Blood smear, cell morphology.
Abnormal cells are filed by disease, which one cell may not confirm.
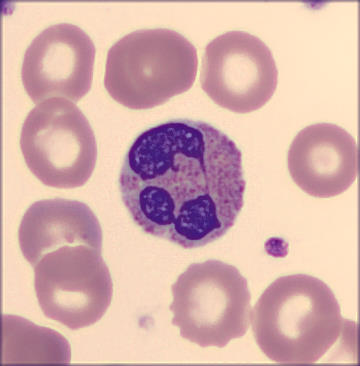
Eosinophil.